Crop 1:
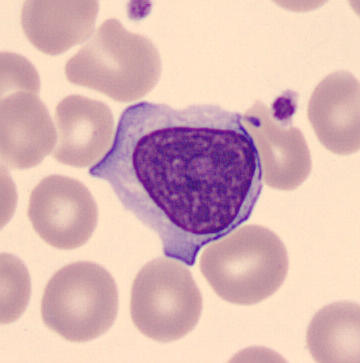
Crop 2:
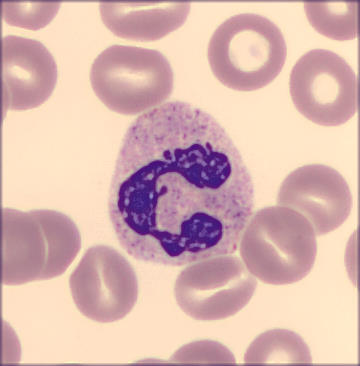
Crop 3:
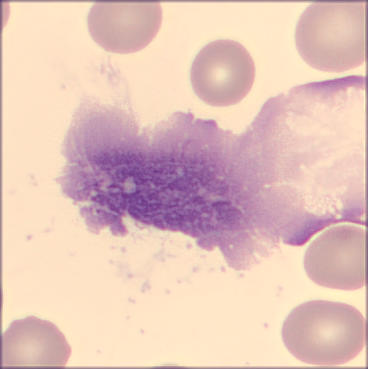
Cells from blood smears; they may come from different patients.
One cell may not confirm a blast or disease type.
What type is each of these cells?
Crop 1: marginal zone lymphoma cell
Crop 2: neutrophil
Crop 3: lysed cell